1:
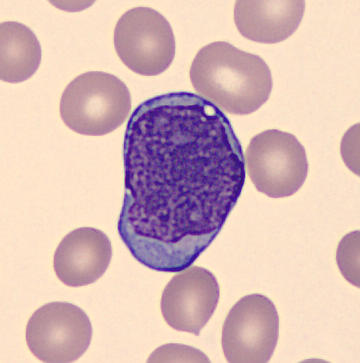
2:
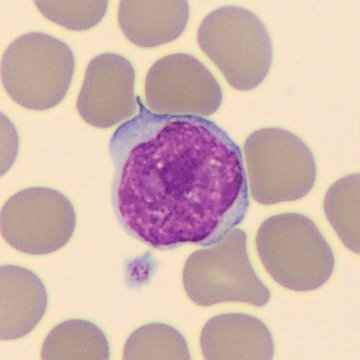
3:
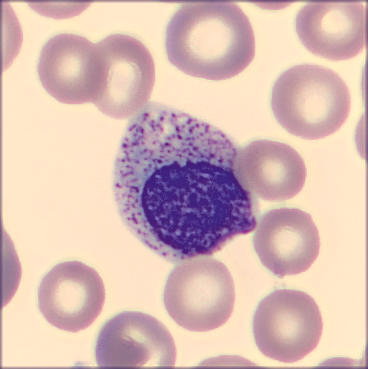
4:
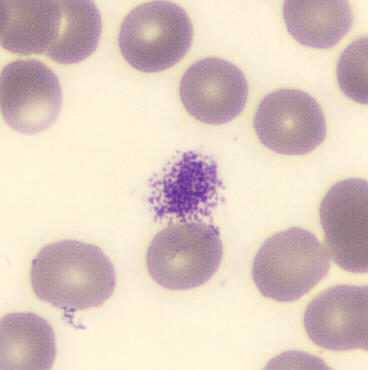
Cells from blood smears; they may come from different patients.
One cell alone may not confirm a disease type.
1: lymphoblast
2: chronic lymphocytic leukemia cell
3: myelocyte
4: giant platelet